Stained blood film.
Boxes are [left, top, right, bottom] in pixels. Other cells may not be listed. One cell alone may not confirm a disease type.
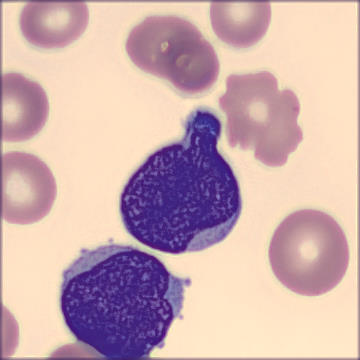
[58, 239, 186, 359]: undifferentiated blast
[119, 110, 245, 257]: undifferentiated blast